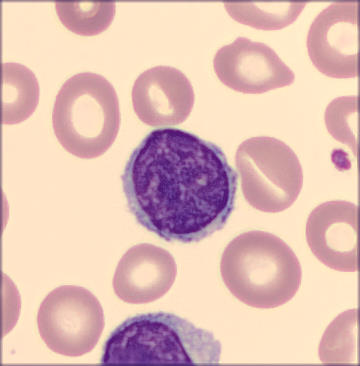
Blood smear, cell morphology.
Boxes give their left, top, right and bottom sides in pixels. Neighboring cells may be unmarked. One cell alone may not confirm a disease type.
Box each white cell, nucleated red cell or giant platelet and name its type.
Chronic lymphocytic leukemia cell: left=114, top=315, right=192, bottom=366
Chronic lymphocytic leukemia cell: left=121, top=126, right=236, bottom=245